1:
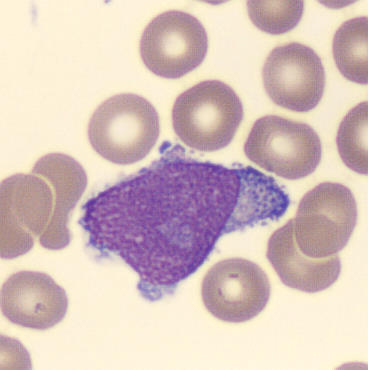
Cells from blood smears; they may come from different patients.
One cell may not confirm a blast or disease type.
Undifferentiated blast.
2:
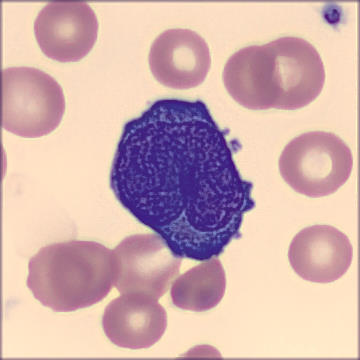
Acute promyelocytic leukemia (AML-M3) cell.
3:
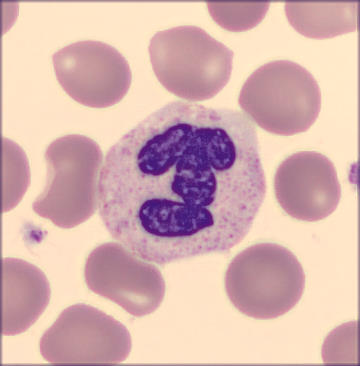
Neutrophil.
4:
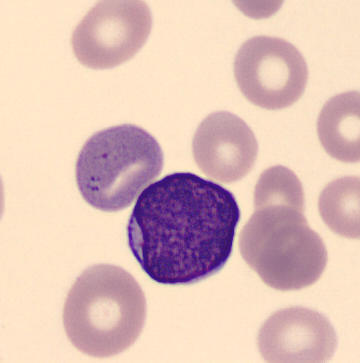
Lymphocyte.
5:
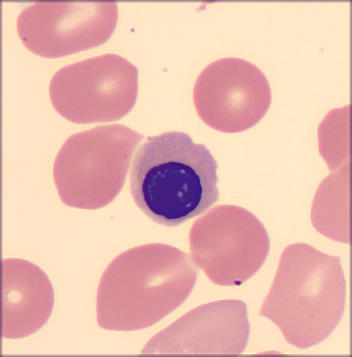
Erythroblast.
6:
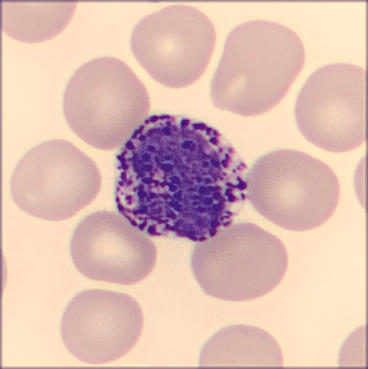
Basophil.